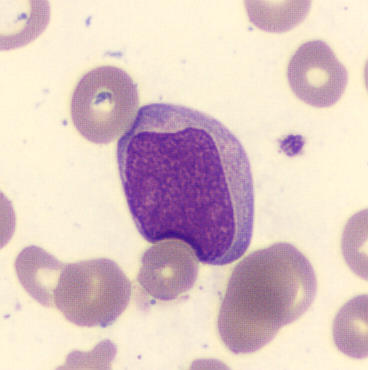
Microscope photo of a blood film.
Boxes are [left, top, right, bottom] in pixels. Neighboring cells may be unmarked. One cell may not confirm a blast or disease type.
Myeloblast: [114, 100, 256, 267]